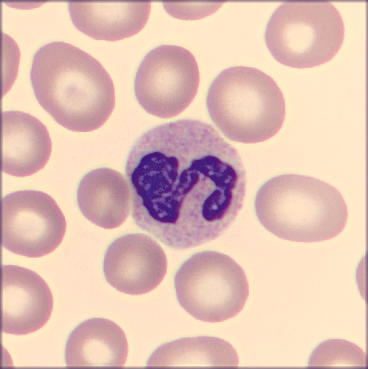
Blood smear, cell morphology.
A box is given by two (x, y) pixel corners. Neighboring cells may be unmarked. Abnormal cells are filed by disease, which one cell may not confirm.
Neutrophil: (124, 118)-(247, 249)